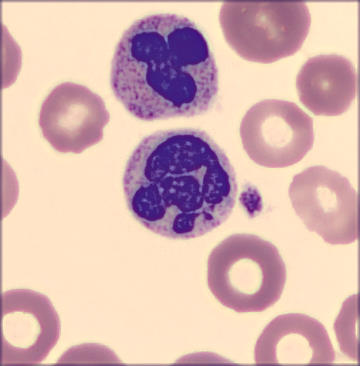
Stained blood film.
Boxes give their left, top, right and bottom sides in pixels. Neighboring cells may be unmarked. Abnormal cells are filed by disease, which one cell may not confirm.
Neutrophil: left=109, top=10, right=219, bottom=121
Neutrophil: left=122, top=125, right=237, bottom=241